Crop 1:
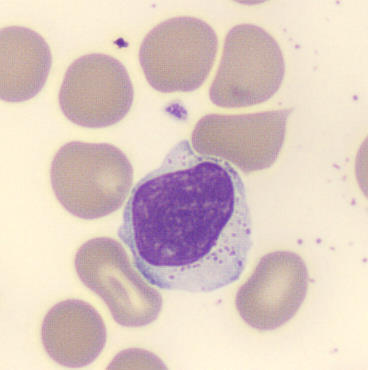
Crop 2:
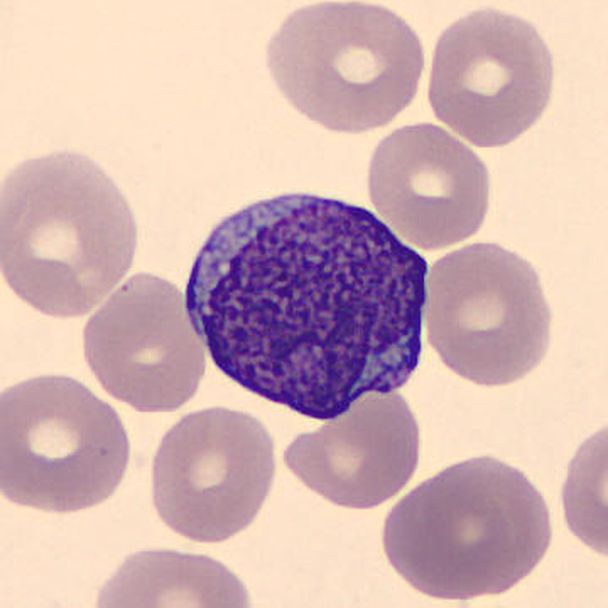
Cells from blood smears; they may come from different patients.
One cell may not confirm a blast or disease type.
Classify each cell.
Crop 1: large granular lymphocyte
Crop 2: myeloblast